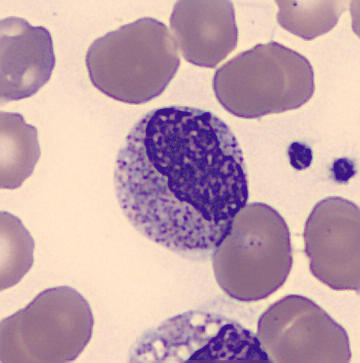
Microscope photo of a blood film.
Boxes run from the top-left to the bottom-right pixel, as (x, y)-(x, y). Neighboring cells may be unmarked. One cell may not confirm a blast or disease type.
Metamyelocyte: (112, 101)-(248, 260)
Metamyelocyte: (122, 304)-(283, 362)